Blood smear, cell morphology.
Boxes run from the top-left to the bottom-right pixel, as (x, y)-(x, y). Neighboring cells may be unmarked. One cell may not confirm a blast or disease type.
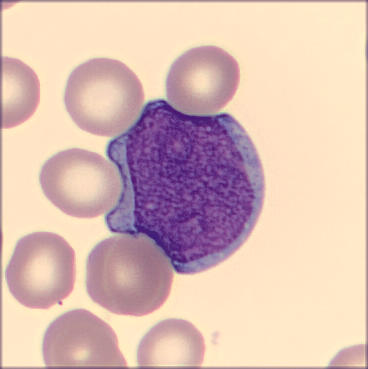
(102, 99)-(265, 274): myeloblast